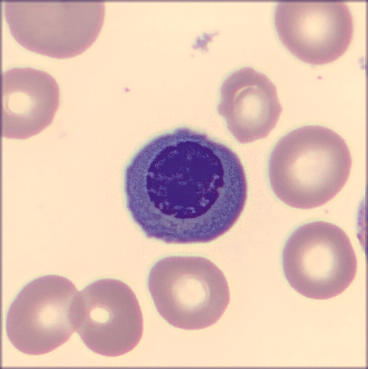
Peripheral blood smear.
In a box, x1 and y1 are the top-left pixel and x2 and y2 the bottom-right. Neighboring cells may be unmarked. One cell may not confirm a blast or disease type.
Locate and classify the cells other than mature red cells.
Erythroblast: x1=122 y1=124 x2=248 y2=246